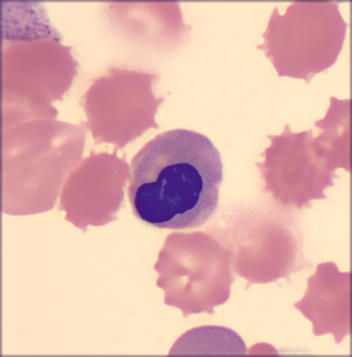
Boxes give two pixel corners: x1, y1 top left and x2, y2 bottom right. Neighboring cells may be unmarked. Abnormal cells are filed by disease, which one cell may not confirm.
Blood smear, cell morphology.
x1=128 y1=128 x2=223 y2=231: erythroblast